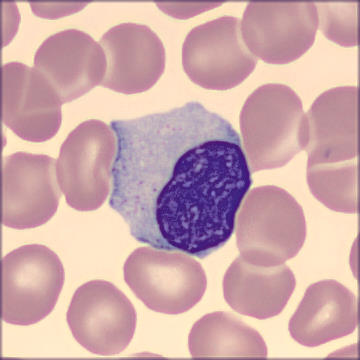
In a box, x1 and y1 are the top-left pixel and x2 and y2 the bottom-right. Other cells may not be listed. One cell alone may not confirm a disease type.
Stained blood film.
x1=109 y1=101 x2=253 y2=260: large granular lymphocyte